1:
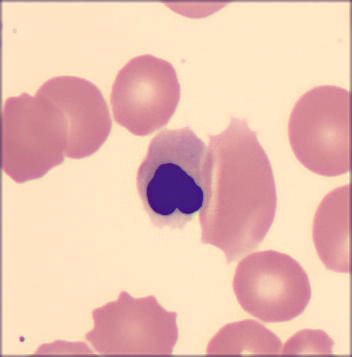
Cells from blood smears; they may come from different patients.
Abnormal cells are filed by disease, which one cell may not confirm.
Erythroblast.
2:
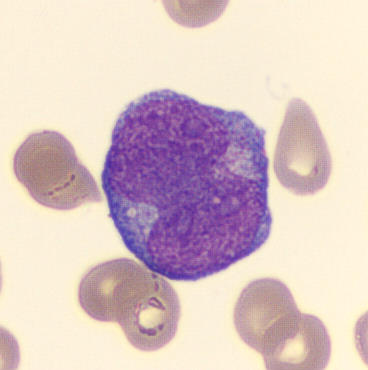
Acute promyelocytic leukemia (AML-M3) cell.
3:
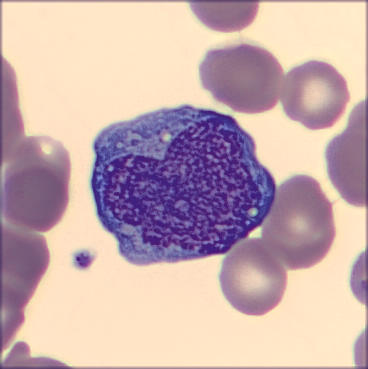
Lymphoblast.